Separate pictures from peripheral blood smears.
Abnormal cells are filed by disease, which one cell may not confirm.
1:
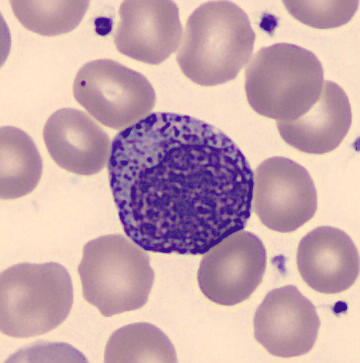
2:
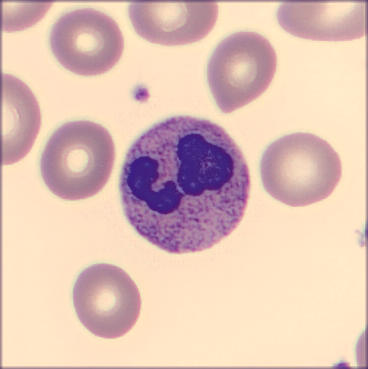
1: promyelocyte
2: neutrophil